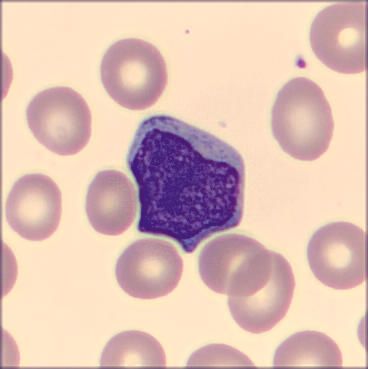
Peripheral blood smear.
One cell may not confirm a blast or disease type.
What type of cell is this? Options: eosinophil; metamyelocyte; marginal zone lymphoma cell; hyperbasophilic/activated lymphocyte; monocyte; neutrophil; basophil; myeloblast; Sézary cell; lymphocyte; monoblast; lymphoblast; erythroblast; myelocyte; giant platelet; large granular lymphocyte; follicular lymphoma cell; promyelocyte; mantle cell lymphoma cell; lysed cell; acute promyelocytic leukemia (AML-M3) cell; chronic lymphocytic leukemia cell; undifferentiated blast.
This is a chronic lymphocytic leukemia cell.